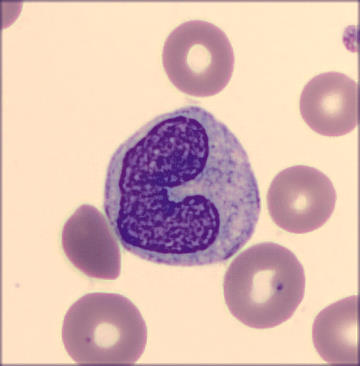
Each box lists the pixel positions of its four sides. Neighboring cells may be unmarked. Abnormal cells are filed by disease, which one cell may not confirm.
Stained blood film.
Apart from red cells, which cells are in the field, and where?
Monocyte: left=102, top=105, right=260, bottom=268